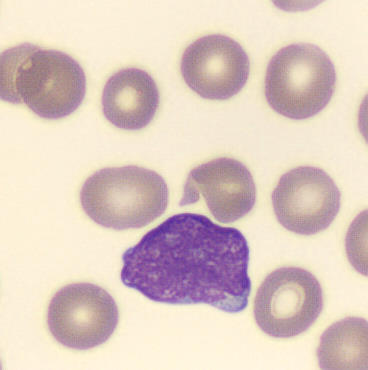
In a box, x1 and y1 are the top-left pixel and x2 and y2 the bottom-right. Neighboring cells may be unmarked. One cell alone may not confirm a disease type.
Microscope photo of a blood film.
Undifferentiated blast: x1=119 y1=210 x2=254 y2=314